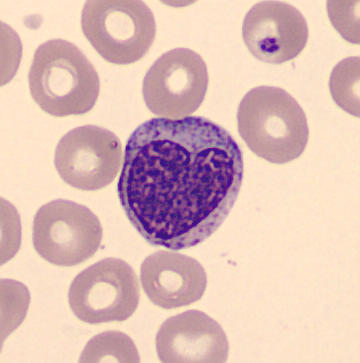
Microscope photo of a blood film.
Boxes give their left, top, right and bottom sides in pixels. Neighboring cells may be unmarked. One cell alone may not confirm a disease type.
left=116, top=114, right=246, bottom=251: metamyelocyte